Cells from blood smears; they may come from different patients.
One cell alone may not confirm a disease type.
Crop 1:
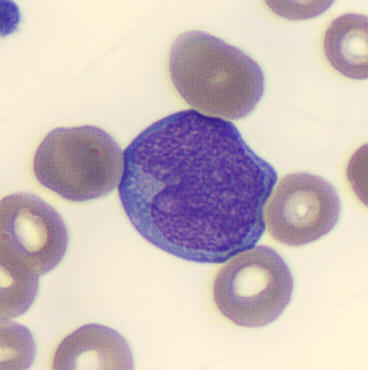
Myeloblast.
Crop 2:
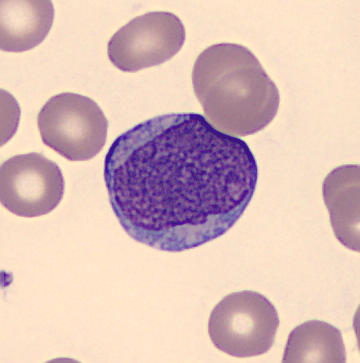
Myeloblast.